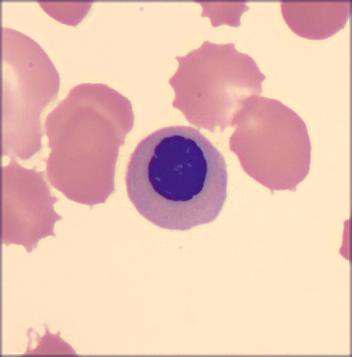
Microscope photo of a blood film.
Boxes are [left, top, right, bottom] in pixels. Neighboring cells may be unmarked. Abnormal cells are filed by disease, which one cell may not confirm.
[125, 123, 228, 231]: erythroblast